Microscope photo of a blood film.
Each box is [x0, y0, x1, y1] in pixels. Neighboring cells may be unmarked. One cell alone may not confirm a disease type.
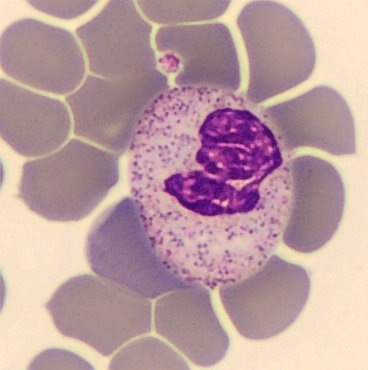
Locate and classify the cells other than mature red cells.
Neutrophil: [120, 79, 291, 294]